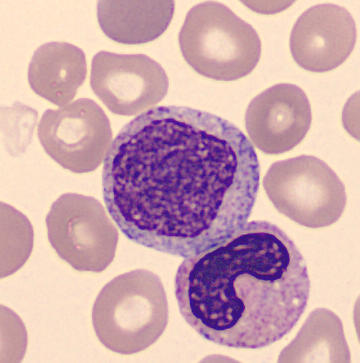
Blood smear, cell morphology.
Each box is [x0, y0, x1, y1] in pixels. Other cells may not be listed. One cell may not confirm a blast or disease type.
Myelocyte: [102, 102, 259, 257]